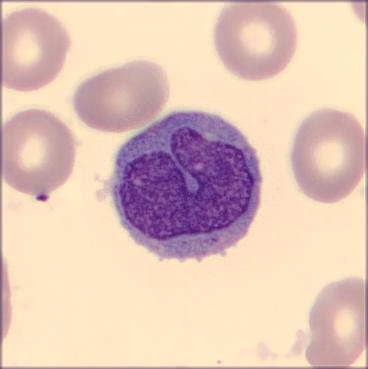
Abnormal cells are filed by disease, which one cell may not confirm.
Microscope photo of a blood film.
Classified as a monocyte.